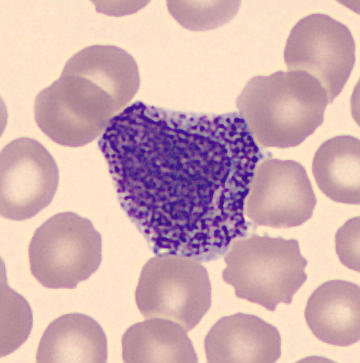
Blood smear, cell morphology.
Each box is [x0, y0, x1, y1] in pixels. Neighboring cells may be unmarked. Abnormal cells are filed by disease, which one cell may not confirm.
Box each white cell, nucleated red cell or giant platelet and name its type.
Promyelocyte: [97, 101, 260, 263]